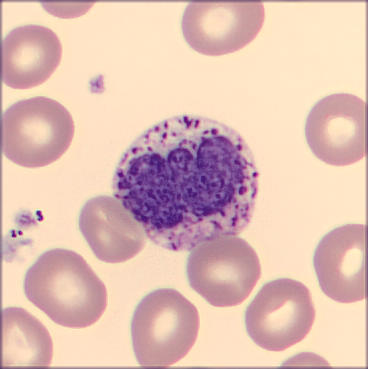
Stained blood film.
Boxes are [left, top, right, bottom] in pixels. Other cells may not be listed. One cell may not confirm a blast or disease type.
Basophil: [111, 111, 259, 252]